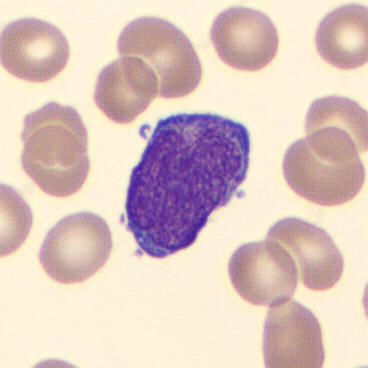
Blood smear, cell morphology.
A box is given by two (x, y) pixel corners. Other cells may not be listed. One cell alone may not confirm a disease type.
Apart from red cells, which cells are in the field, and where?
Acute promyelocytic leukemia (AML-M3) cell: (121, 107)-(255, 261)